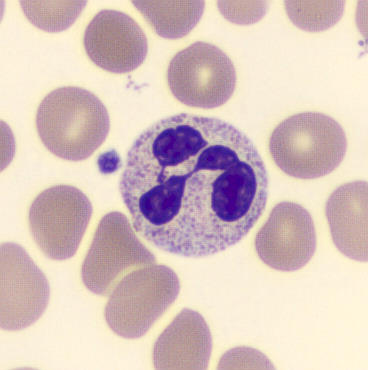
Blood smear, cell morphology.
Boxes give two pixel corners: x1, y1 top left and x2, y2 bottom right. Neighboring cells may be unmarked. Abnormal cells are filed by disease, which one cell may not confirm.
Neutrophil: x1=117 y1=110 x2=271 y2=261